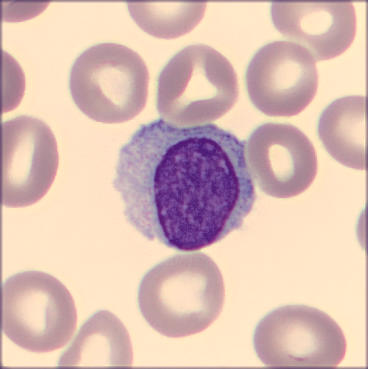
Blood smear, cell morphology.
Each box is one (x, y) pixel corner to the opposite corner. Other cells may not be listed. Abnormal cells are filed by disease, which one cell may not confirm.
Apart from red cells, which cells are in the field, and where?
Marginal zone lymphoma cell: (113, 117) to (256, 254)